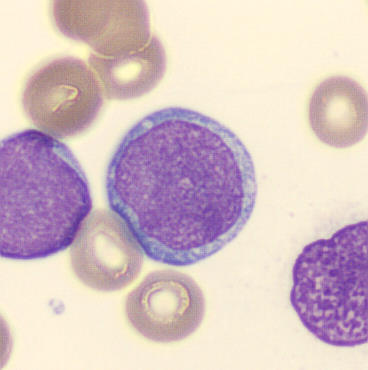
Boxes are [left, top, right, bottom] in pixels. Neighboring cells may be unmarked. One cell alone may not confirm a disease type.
Blood smear, cell morphology.
Monoblast: [5, 140, 85, 249]
Monoblast: [101, 104, 260, 267]